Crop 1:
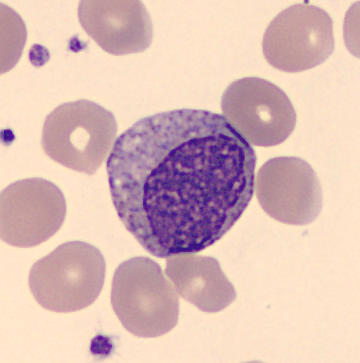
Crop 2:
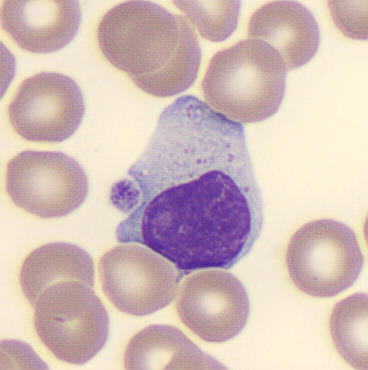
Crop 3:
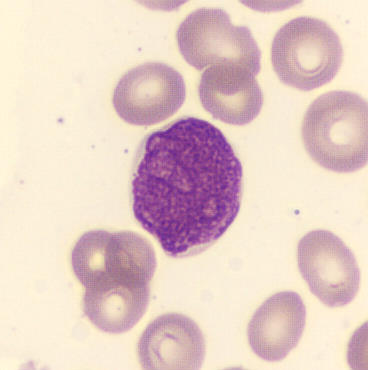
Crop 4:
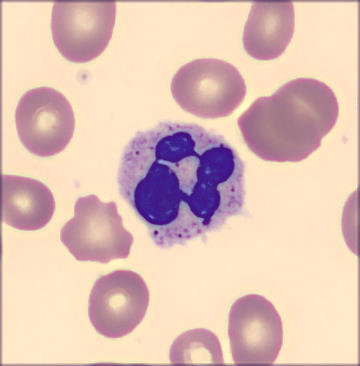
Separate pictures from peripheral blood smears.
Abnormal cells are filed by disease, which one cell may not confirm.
Crop 1: myelocyte
Crop 2: large granular lymphocyte
Crop 3: lymphoblast
Crop 4: neutrophil